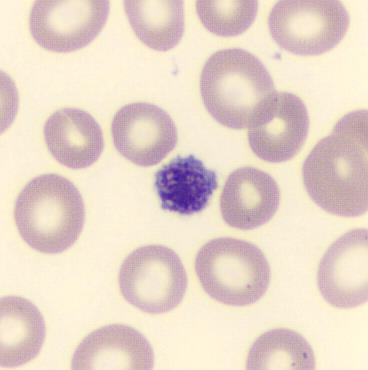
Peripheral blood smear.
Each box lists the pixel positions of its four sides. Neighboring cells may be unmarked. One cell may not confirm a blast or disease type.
Giant platelet: left=151, top=155, right=222, bottom=216